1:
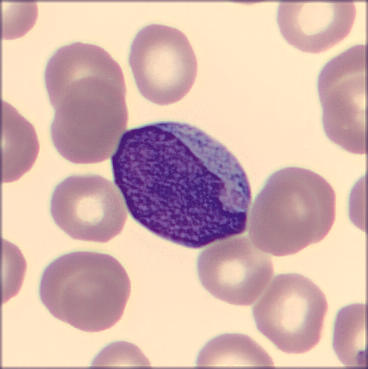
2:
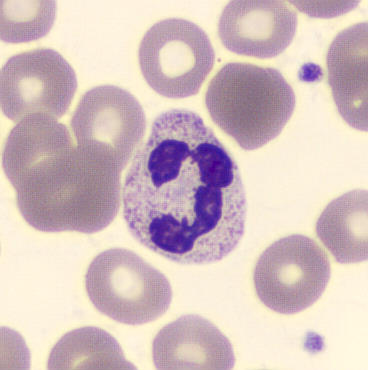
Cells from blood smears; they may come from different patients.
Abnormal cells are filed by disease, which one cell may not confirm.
1: myeloblast
2: neutrophil